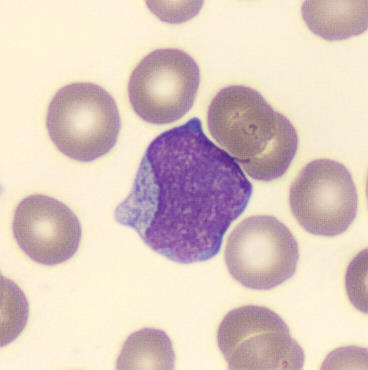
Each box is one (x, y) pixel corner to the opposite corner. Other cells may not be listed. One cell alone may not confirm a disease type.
Microscope photo of a blood film.
(113, 117) to (253, 267): undifferentiated blast